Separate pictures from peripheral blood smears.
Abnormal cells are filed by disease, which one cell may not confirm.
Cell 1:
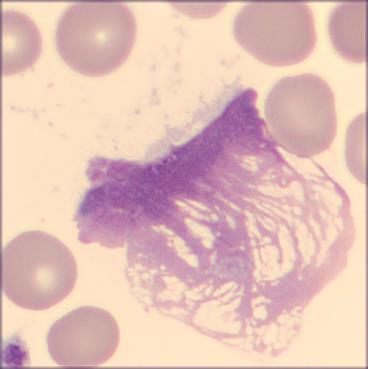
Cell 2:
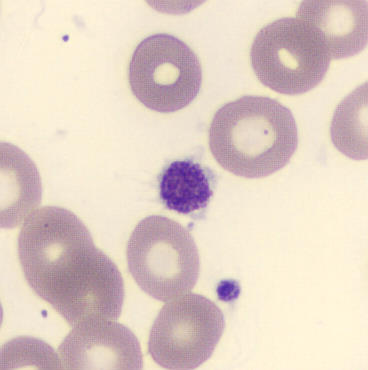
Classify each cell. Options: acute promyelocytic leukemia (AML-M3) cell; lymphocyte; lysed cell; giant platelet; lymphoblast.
Cell 1: lysed cell
Cell 2: giant platelet